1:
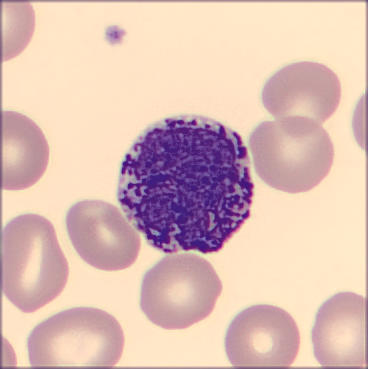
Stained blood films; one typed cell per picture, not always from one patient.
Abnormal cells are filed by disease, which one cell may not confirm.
Basophil.
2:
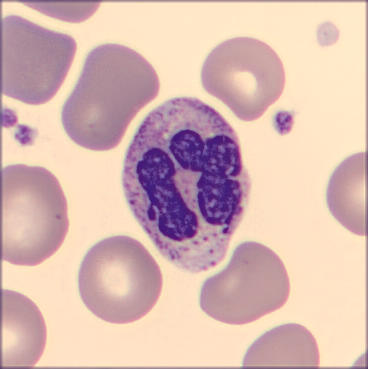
Neutrophil.
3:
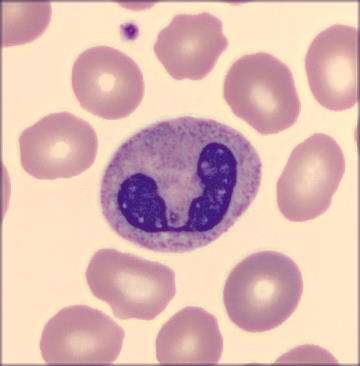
Neutrophil.
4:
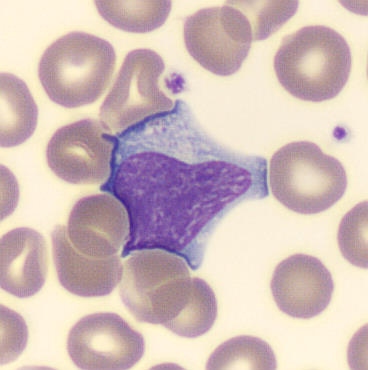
Hyperbasophilic/activated lymphocyte.
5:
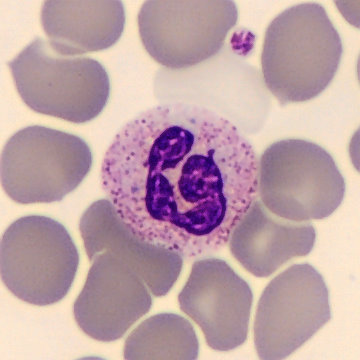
Neutrophil.
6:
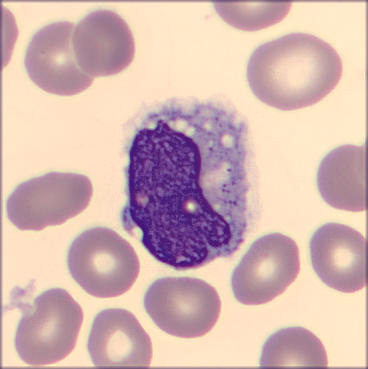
Monocyte.